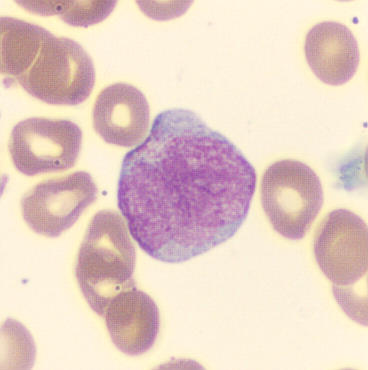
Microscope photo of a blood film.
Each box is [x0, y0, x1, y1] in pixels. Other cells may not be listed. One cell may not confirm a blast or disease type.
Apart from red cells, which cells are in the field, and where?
Acute promyelocytic leukemia (AML-M3) cell: [114, 107, 260, 268]